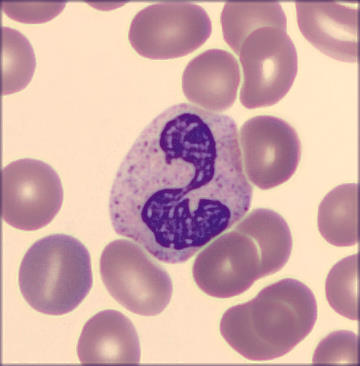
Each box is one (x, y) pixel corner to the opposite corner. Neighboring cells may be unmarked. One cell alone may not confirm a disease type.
Stained blood film.
Neutrophil: (106, 102) to (250, 266)